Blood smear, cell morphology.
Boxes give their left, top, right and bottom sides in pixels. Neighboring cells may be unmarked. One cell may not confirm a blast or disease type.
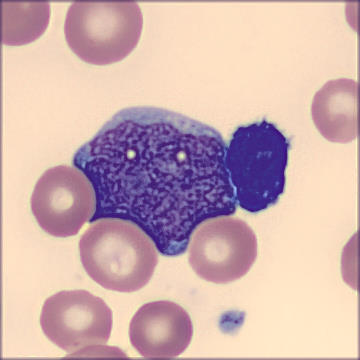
left=72, top=103, right=237, bottom=257: undifferentiated blast